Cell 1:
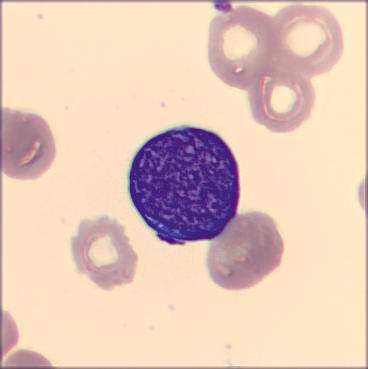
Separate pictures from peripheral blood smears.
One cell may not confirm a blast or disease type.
Lymphoblast.
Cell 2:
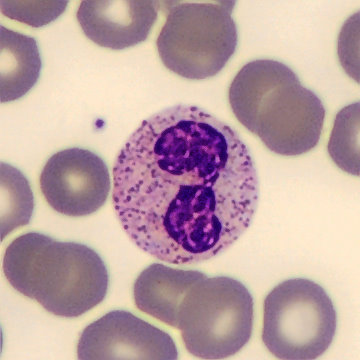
Neutrophil.
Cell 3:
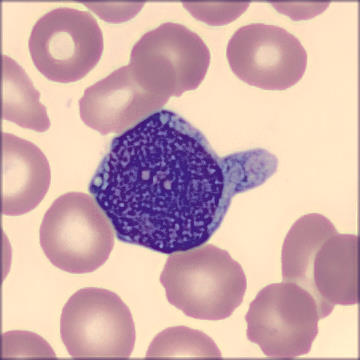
Lymphoblast.
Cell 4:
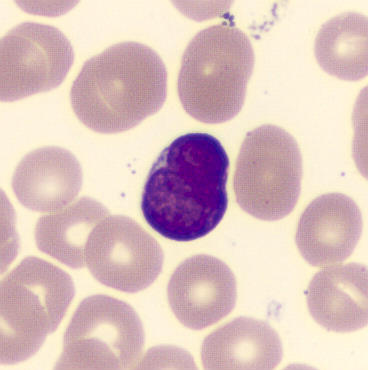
Follicular lymphoma cell.